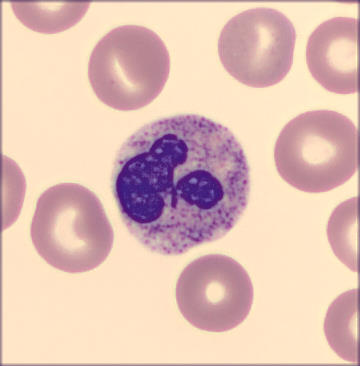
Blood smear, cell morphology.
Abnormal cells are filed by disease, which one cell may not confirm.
This is a neutrophil.